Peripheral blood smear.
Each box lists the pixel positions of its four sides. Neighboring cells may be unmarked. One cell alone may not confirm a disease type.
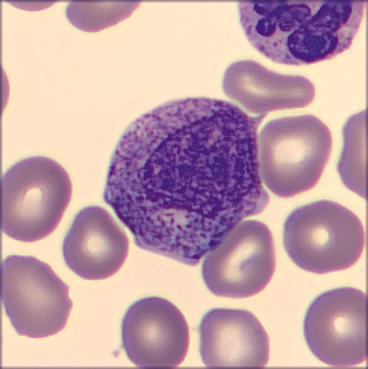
left=101, top=95, right=267, bottom=266: promyelocyte